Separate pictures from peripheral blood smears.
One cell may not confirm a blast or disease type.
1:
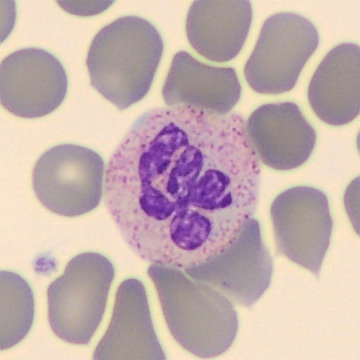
Neutrophil.
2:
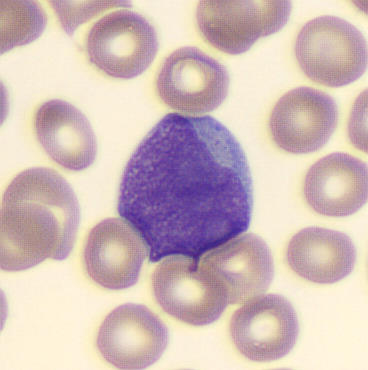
Myeloblast.
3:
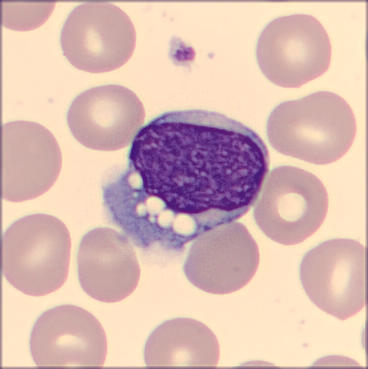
Chronic lymphocytic leukemia cell.
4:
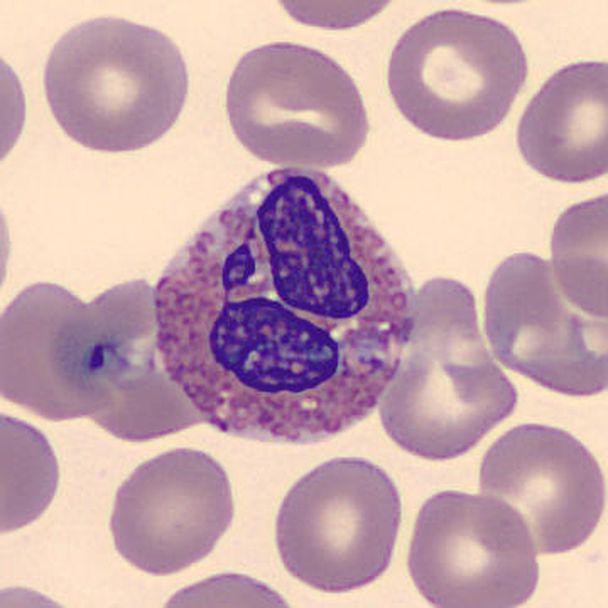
Eosinophil.